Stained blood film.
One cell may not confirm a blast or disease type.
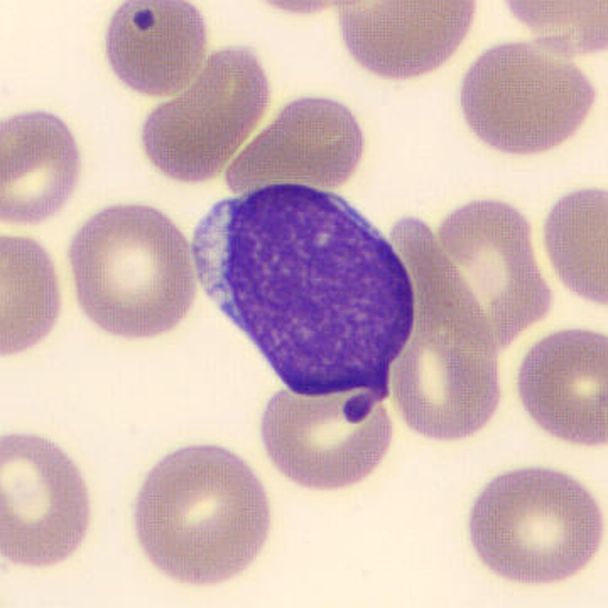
Undifferentiated blast.